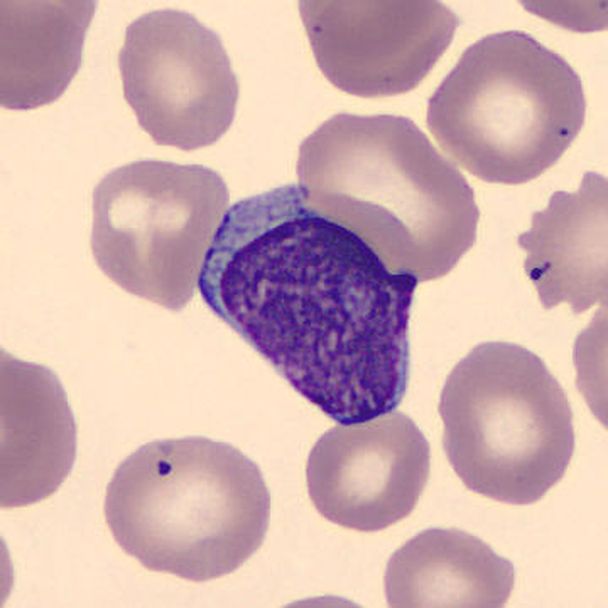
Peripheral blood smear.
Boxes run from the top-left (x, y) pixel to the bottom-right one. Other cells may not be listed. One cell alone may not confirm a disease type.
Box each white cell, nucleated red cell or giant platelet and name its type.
Lymphocyte: (199, 179) to (420, 426)